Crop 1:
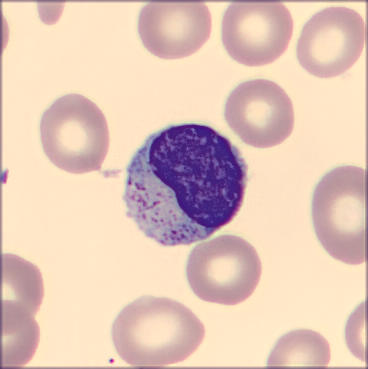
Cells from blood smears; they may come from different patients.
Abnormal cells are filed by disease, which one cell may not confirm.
Large granular lymphocyte.
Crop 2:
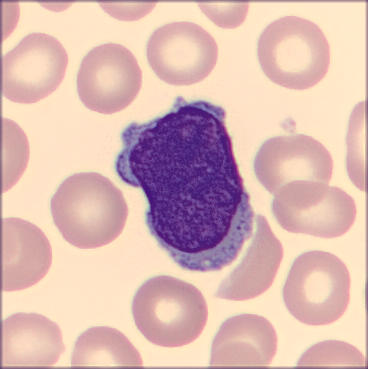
Sézary cell.